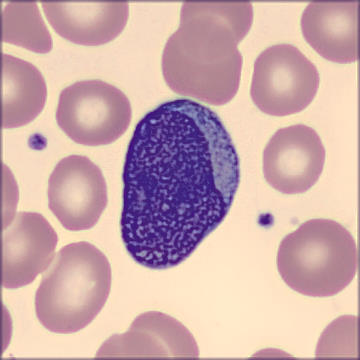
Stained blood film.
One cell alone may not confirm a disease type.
The cell is a myeloblast.